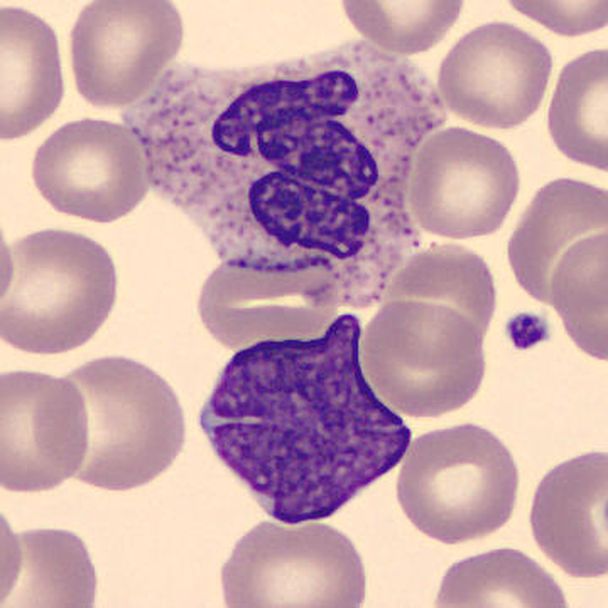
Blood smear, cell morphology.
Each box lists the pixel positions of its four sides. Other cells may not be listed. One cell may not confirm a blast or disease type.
left=192, top=304, right=402, bottom=512: follicular lymphoma cell